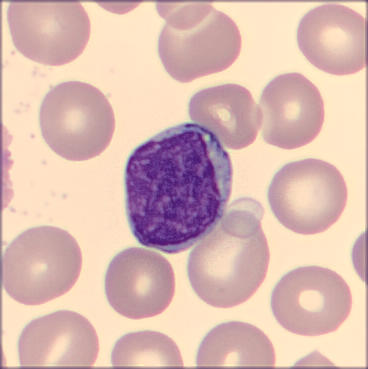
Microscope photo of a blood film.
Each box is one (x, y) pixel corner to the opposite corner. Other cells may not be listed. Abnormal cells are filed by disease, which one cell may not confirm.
(121, 121) to (233, 253): chronic lymphocytic leukemia cell